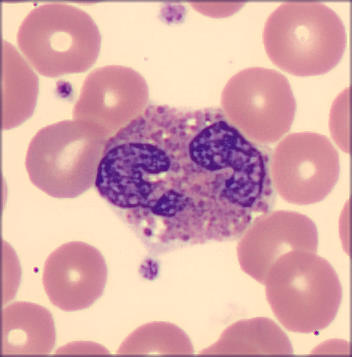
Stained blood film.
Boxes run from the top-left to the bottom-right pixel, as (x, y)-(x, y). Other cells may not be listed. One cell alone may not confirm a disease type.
Eosinophil: (94, 101)-(274, 254)